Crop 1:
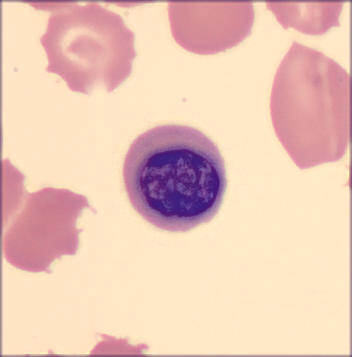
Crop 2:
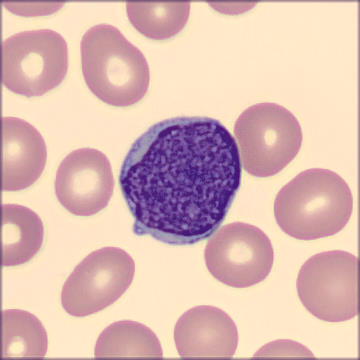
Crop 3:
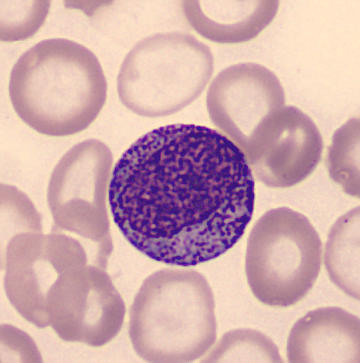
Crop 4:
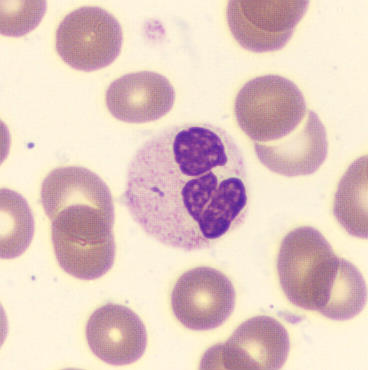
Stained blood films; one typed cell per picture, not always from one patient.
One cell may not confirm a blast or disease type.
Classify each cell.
Crop 1: erythroblast
Crop 2: undifferentiated blast
Crop 3: promyelocyte
Crop 4: neutrophil